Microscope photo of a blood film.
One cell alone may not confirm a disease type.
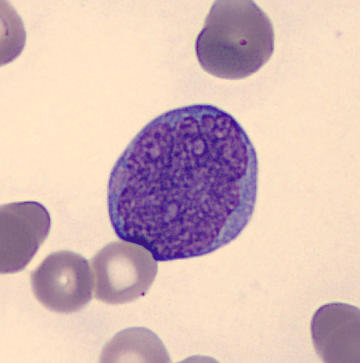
Cell type: lymphoblast.